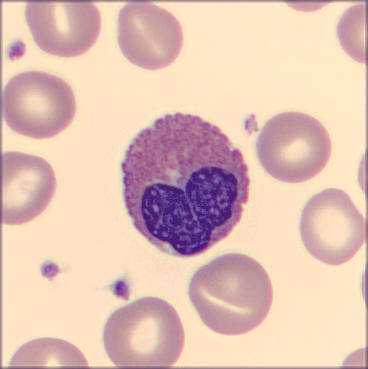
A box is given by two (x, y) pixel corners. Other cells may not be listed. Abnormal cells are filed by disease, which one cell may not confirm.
Peripheral blood smear.
Eosinophil: (119, 109)-(251, 258)